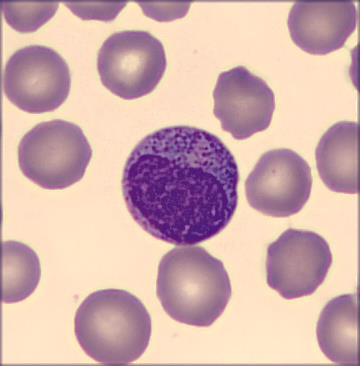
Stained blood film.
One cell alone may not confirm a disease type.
The cell is a myelocyte.